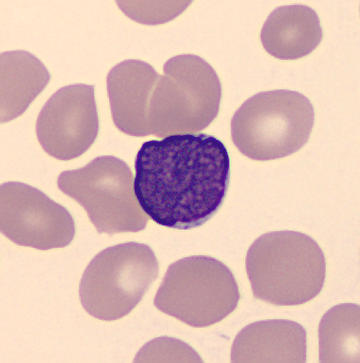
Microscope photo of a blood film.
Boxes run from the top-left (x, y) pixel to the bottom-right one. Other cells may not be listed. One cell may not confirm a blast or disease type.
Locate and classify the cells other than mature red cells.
Follicular lymphoma cell: (132, 130) to (231, 230)